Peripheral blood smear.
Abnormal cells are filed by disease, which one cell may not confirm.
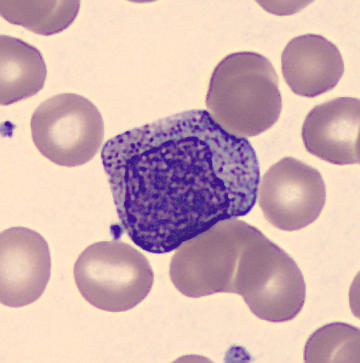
Cell type: myelocyte.